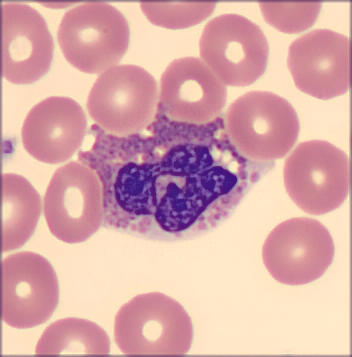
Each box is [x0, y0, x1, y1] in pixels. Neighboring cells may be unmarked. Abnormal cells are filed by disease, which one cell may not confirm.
Peripheral blood smear.
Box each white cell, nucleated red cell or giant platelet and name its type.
Eosinophil: [81, 106, 259, 245]